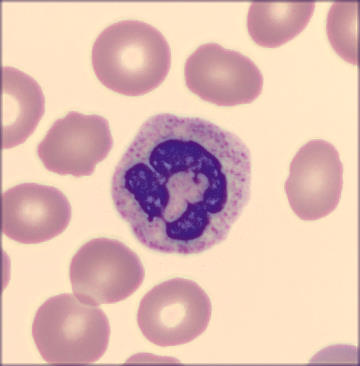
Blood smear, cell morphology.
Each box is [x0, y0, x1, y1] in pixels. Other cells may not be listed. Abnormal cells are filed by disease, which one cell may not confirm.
Neutrophil: [109, 112, 251, 258]